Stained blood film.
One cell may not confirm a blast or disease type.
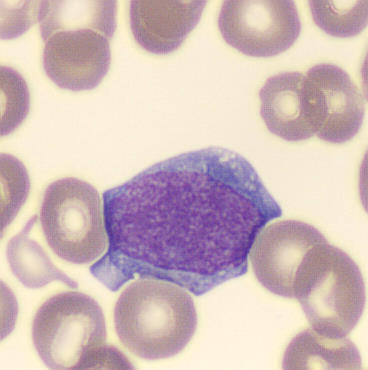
This is an undifferentiated blast.